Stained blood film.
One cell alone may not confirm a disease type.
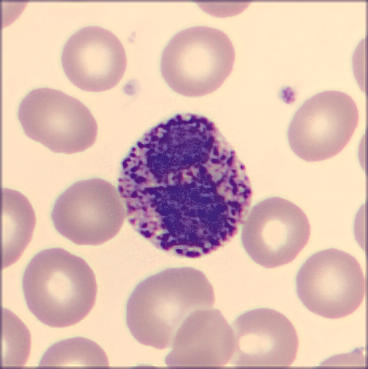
The cell is a basophil.